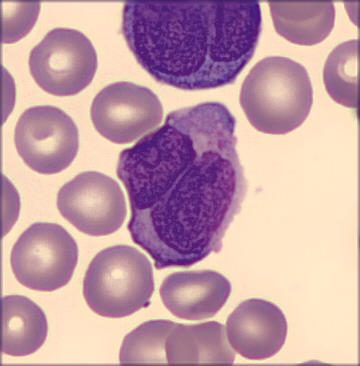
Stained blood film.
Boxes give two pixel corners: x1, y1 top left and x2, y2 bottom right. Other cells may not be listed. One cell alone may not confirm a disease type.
Acute promyelocytic leukemia (AML-M3) cell: x1=115 y1=102 x2=248 y2=269
Acute promyelocytic leukemia (AML-M3) cell: x1=122 y1=0 x2=252 y2=71